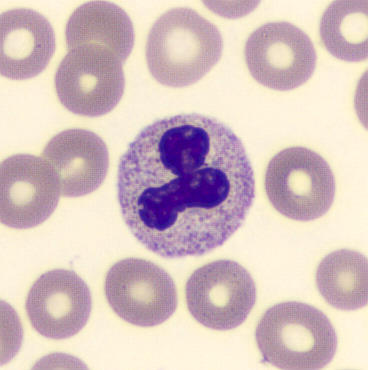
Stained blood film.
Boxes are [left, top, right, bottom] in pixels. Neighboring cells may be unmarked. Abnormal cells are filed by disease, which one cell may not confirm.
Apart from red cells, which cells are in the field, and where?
Neutrophil: [114, 110, 258, 261]